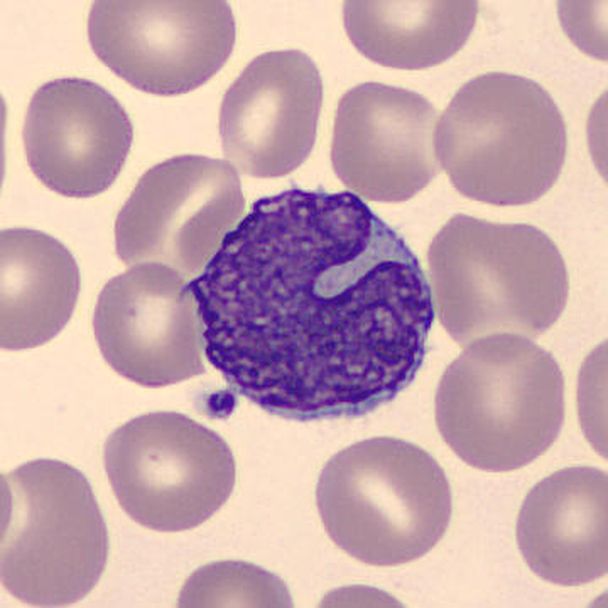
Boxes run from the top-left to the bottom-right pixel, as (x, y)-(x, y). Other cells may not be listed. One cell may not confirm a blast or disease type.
Microscope photo of a blood film.
Monocyte: (187, 183)-(438, 428)